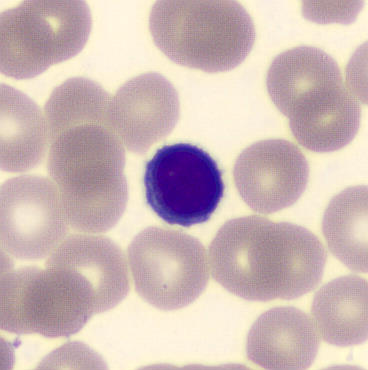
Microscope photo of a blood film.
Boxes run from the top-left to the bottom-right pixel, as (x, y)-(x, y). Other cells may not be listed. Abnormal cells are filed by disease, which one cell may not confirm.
Lymphocyte: (139, 140)-(226, 227)